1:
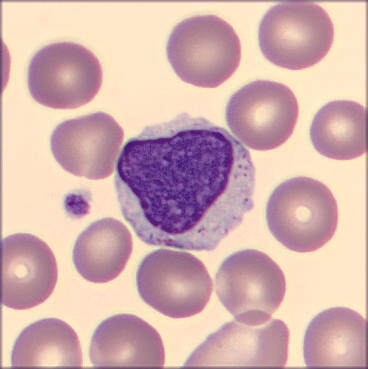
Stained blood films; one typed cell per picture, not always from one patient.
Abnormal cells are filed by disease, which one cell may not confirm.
Large granular lymphocyte.
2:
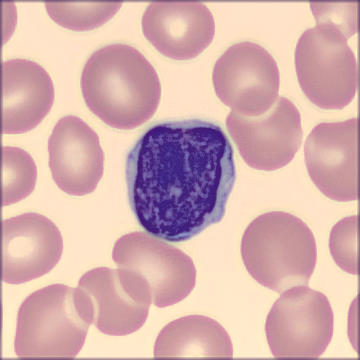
Chronic lymphocytic leukemia cell.
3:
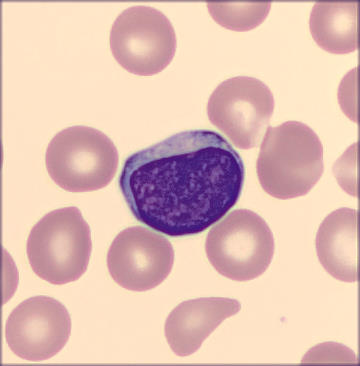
Lymphocyte.